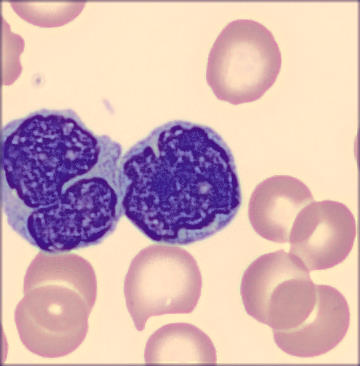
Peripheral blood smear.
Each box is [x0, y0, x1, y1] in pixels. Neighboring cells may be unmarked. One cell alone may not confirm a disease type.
Follicular lymphoma cell: [0, 105, 125, 255]
Follicular lymphoma cell: [118, 118, 243, 246]